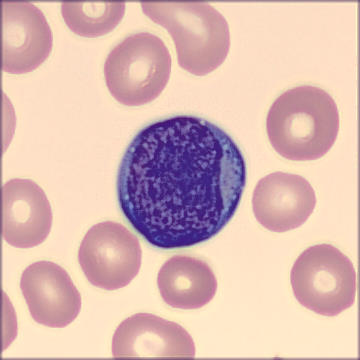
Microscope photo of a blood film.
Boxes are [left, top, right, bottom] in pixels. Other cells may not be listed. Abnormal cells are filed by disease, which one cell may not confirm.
Lymphoblast: [113, 113, 249, 252]